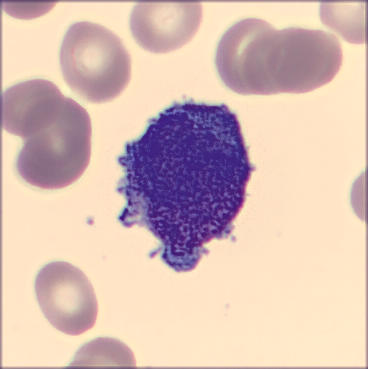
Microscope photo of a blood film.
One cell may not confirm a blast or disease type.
The cell is an acute promyelocytic leukemia (AML-M3) cell.